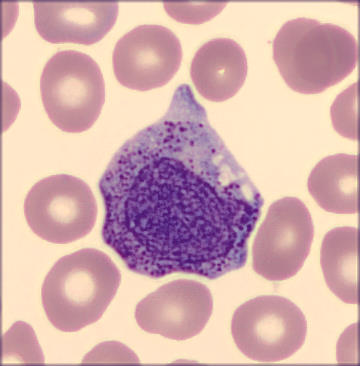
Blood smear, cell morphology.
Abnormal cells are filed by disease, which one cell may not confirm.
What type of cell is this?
This is a myelocyte.